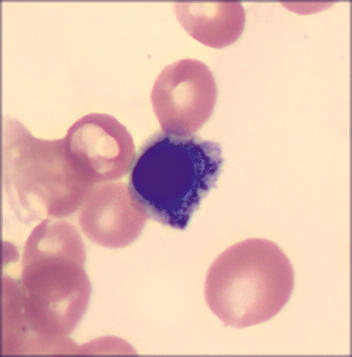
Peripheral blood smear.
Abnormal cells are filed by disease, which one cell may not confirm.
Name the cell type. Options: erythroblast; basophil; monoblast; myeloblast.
This is an erythroblast.